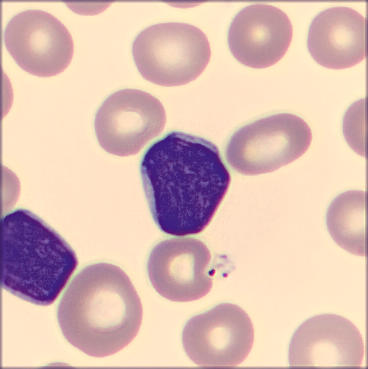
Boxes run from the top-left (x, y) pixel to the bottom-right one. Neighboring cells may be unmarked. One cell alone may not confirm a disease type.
Peripheral blood smear.
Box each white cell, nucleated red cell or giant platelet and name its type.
Chronic lymphocytic leukemia cell: (1, 208) to (77, 305)
Chronic lymphocytic leukemia cell: (138, 129) to (231, 235)